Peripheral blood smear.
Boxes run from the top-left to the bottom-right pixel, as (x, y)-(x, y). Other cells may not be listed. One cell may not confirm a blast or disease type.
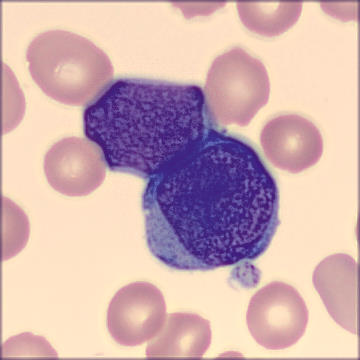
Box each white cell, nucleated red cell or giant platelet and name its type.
Lymphoblast: (61, 71)-(205, 166)
Lymphoblast: (135, 120)-(281, 273)